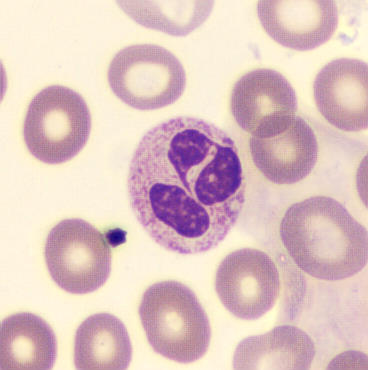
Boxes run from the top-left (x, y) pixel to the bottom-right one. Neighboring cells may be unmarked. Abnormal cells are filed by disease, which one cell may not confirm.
Peripheral blood smear.
Neutrophil: (125, 114) to (247, 257)